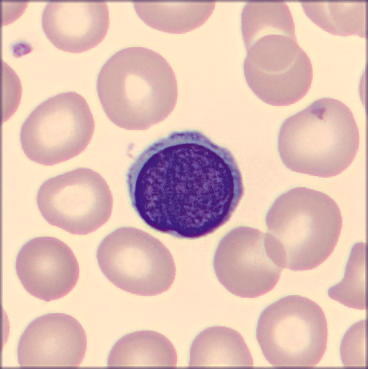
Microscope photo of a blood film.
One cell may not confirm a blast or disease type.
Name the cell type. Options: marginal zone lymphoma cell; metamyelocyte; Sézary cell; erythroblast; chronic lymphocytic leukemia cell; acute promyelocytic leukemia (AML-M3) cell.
The cell is a Sézary cell.